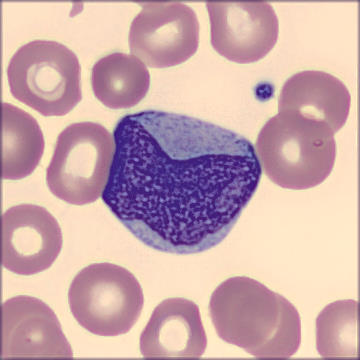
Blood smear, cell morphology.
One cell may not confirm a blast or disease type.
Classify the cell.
This is a myeloblast.